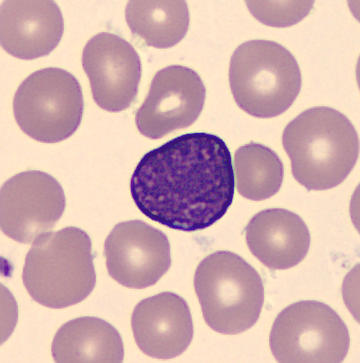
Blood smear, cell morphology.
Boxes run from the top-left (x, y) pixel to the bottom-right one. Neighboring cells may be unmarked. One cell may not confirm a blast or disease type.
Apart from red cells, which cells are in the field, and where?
Lymphoblast: (128, 130) to (235, 233)